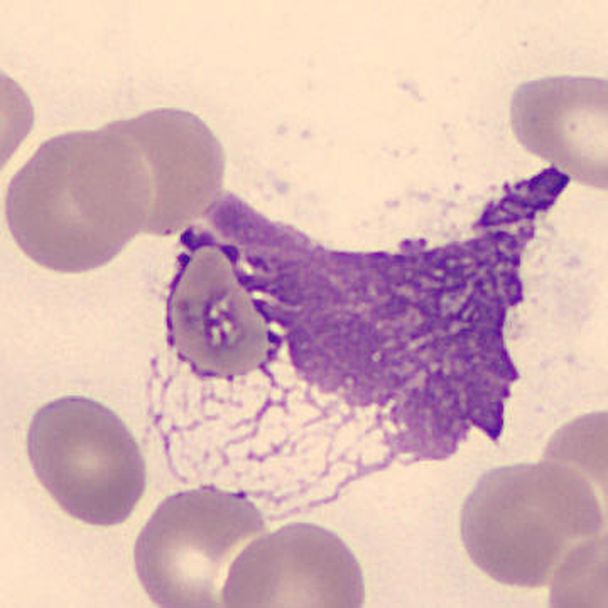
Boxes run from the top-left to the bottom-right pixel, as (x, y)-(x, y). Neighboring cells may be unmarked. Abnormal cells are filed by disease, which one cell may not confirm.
Stained blood film.
Lysed cell: (139, 145)-(511, 501)